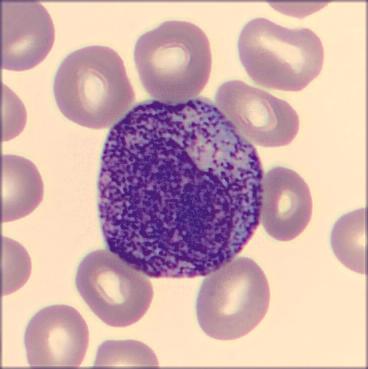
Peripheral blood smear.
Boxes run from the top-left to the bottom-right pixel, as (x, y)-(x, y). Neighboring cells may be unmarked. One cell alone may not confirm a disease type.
Promyelocyte: (93, 93)-(264, 279)